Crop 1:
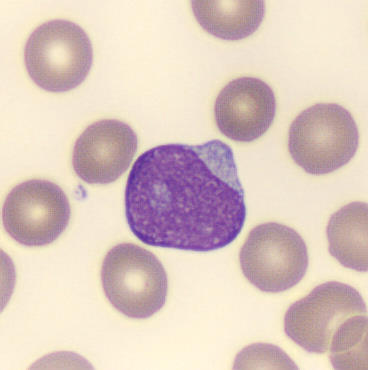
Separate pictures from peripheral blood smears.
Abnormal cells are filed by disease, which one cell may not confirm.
Undifferentiated blast.
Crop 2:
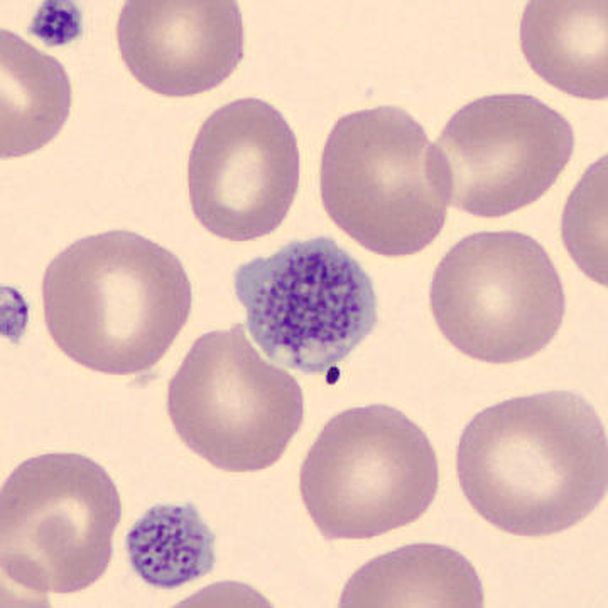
Giant platelet.
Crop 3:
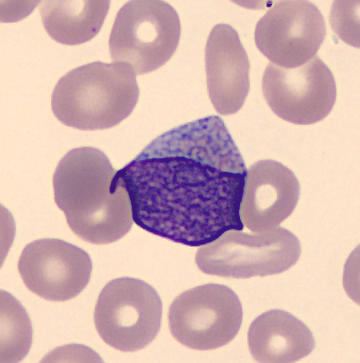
Myeloblast.
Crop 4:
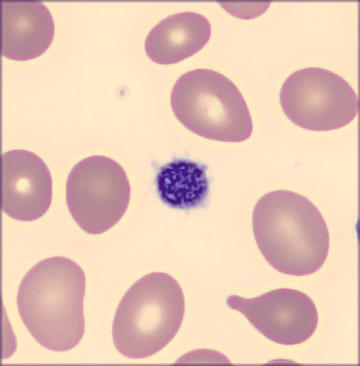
Giant platelet.